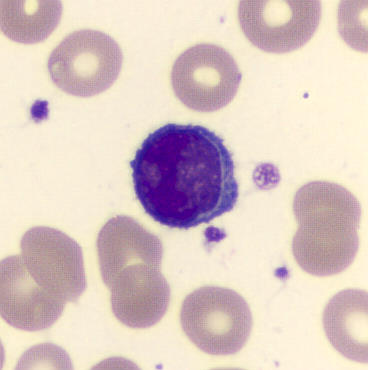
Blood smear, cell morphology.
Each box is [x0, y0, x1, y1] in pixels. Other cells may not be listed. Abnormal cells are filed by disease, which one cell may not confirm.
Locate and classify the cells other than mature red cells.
Lymphocyte: [128, 119, 240, 230]